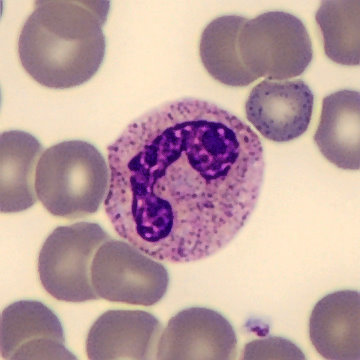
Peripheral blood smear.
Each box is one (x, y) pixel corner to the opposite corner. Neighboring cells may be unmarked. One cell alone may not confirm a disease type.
(102, 95) to (268, 266): neutrophil